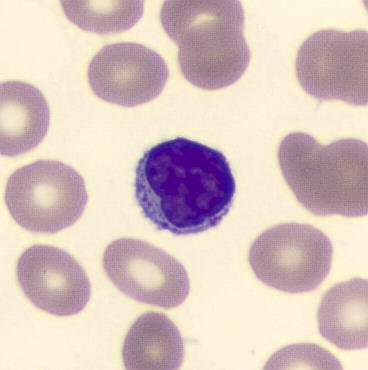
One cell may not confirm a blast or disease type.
Peripheral blood smear.
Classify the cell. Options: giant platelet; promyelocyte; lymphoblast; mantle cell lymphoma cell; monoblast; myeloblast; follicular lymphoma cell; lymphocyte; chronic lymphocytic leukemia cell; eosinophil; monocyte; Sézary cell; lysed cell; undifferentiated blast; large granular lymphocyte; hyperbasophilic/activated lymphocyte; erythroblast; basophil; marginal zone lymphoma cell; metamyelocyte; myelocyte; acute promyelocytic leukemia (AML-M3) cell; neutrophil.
This is a large granular lymphocyte.